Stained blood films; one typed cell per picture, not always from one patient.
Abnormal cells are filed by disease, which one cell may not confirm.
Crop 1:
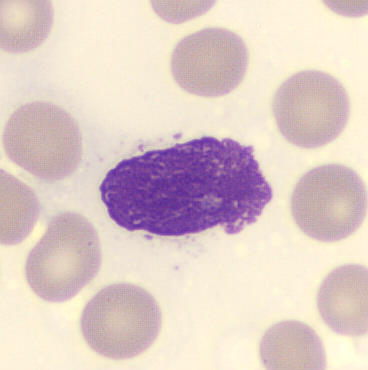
Lysed cell.
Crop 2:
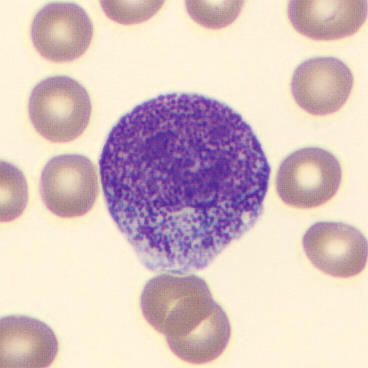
Promyelocyte.
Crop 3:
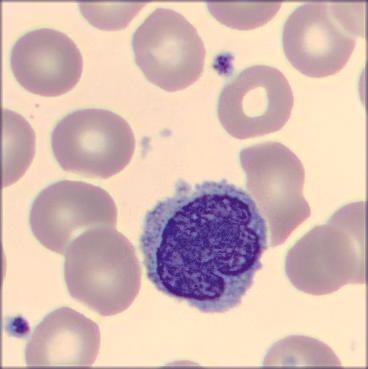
Monocyte.
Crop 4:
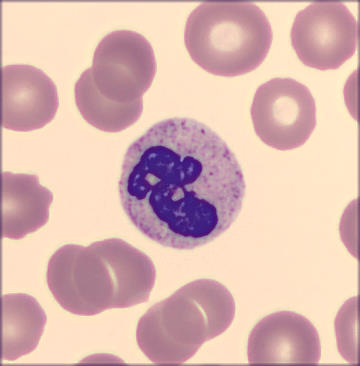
Neutrophil.
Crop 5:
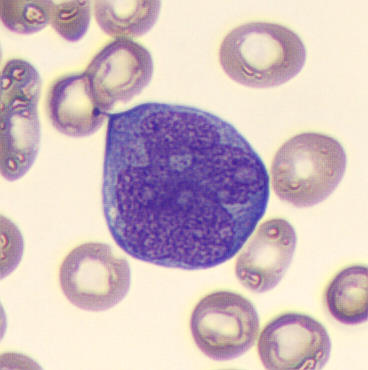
Acute promyelocytic leukemia (AML-M3) cell.
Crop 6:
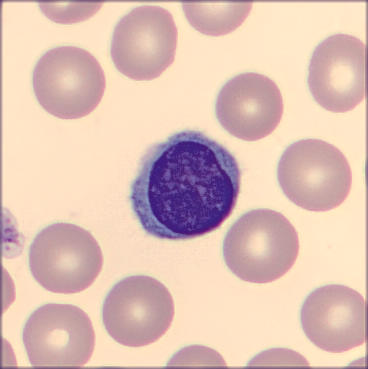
Lymphocyte.
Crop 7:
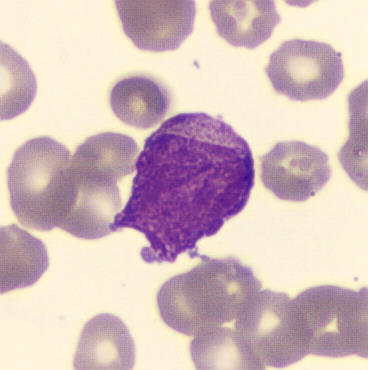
Acute promyelocytic leukemia (AML-M3) cell.
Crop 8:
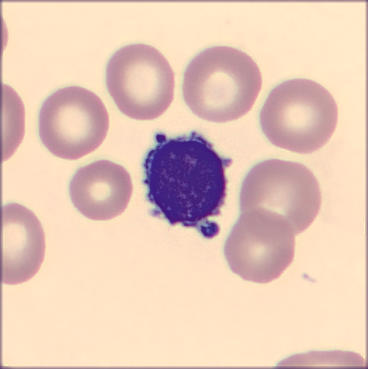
Chronic lymphocytic leukemia cell.